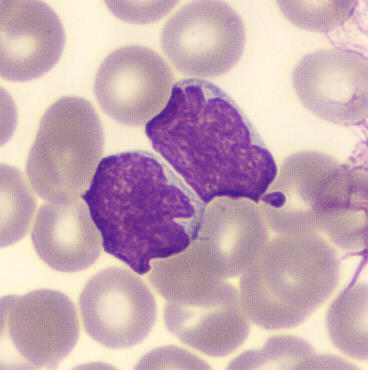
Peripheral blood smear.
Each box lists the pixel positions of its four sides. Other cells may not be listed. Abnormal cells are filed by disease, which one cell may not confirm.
left=81, top=148, right=199, bottom=272: mantle cell lymphoma cell
left=145, top=75, right=276, bottom=207: mantle cell lymphoma cell